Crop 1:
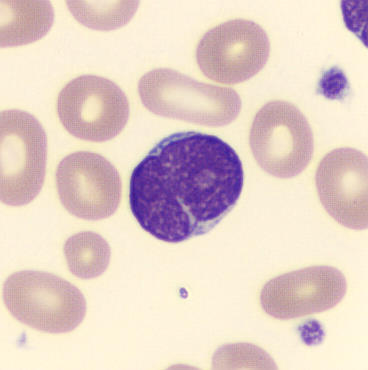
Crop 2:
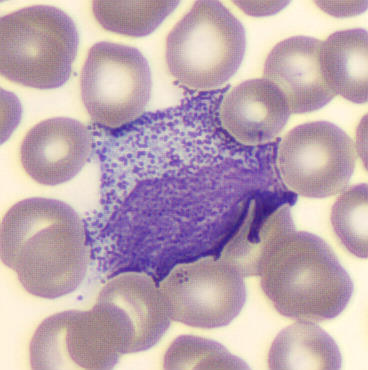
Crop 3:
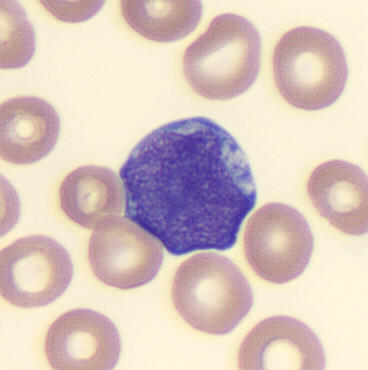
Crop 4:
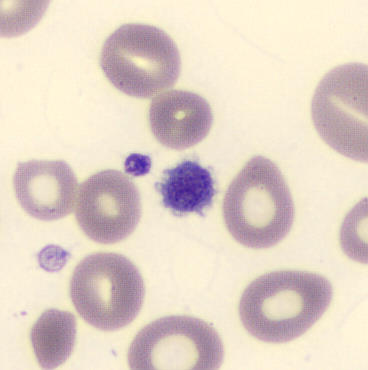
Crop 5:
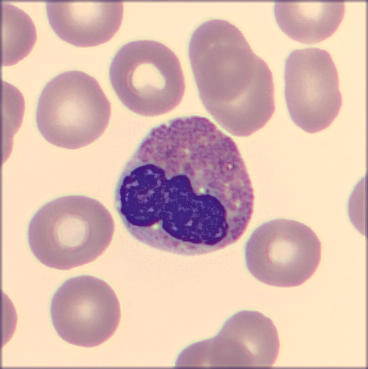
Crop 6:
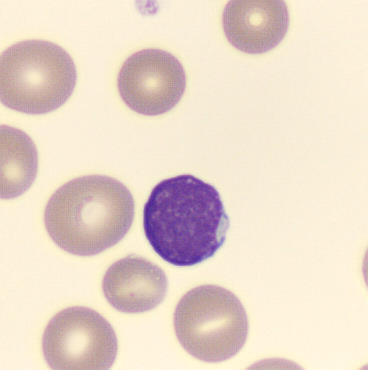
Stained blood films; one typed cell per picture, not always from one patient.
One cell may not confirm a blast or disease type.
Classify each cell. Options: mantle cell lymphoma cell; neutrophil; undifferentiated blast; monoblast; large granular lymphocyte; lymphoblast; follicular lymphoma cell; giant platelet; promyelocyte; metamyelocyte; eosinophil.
Crop 1: mantle cell lymphoma cell
Crop 2: promyelocyte
Crop 3: undifferentiated blast
Crop 4: giant platelet
Crop 5: eosinophil
Crop 6: follicular lymphoma cell